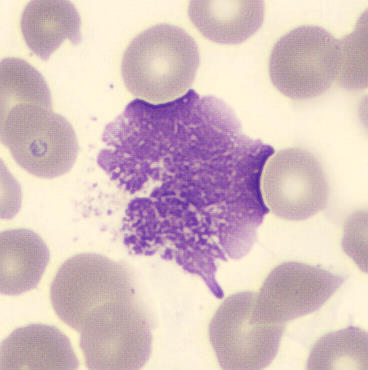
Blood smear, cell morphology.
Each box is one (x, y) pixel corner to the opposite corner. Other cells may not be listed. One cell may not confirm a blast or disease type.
Lysed cell: (96, 84) to (273, 301)